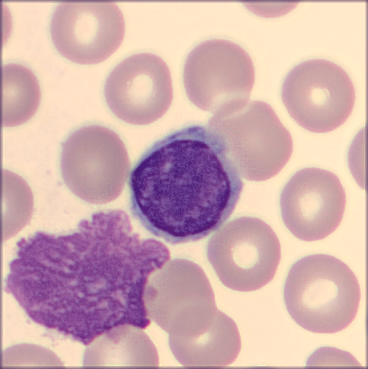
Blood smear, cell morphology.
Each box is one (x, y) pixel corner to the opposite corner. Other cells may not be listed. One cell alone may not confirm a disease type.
(13, 217) to (156, 335): lysed cell
(128, 124) to (242, 243): chronic lymphocytic leukemia cell